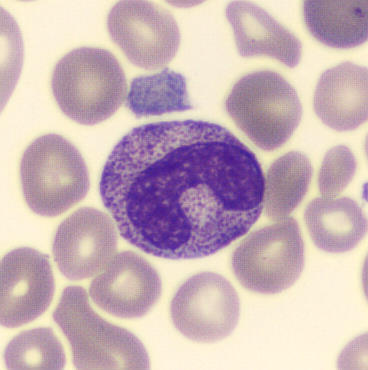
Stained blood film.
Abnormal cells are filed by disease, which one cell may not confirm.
The cell is a metamyelocyte.